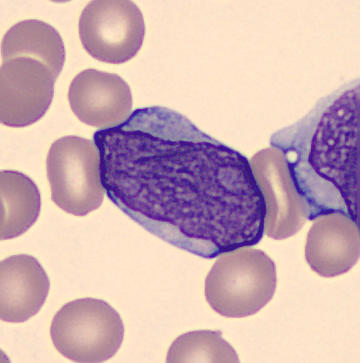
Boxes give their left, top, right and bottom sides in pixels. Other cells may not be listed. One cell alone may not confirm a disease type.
Microscope photo of a blood film.
Lymphoblast: left=90, top=103, right=265, bottom=261